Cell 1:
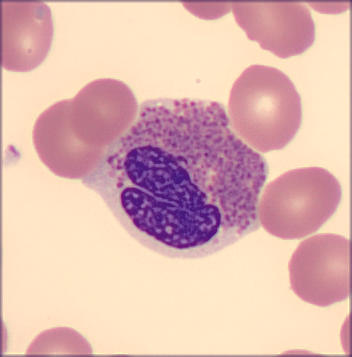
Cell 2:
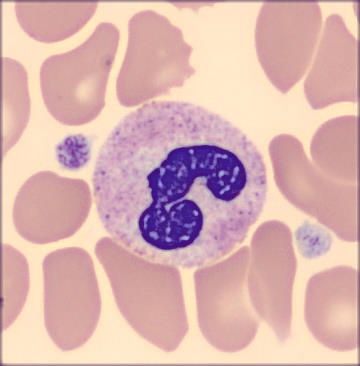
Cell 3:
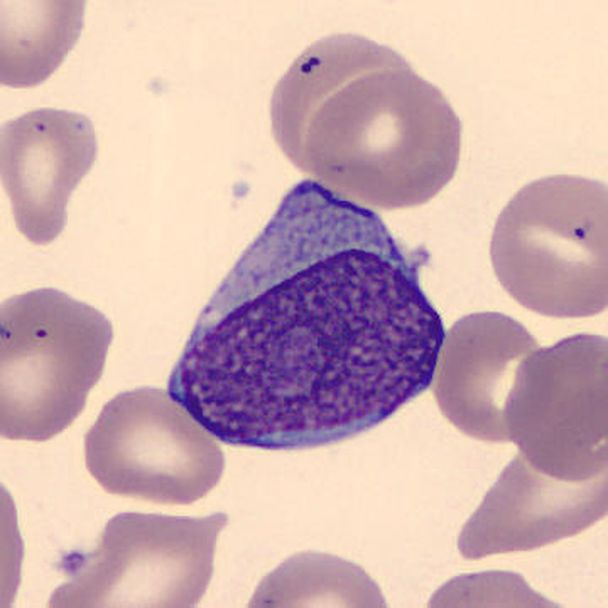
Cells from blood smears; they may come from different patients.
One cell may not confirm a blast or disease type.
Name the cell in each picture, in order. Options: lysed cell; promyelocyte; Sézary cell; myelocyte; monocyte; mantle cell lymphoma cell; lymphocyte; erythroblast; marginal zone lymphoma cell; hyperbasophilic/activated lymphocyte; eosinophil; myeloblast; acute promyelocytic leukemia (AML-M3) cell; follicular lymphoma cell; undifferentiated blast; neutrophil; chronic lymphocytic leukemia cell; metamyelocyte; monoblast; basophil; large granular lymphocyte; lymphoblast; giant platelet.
Cell 1: eosinophil
Cell 2: neutrophil
Cell 3: myeloblast